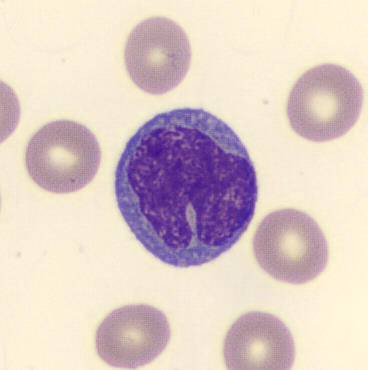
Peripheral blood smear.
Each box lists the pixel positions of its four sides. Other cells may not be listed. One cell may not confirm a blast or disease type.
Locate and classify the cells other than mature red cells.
Monocyte: left=112, top=106, right=261, bottom=269